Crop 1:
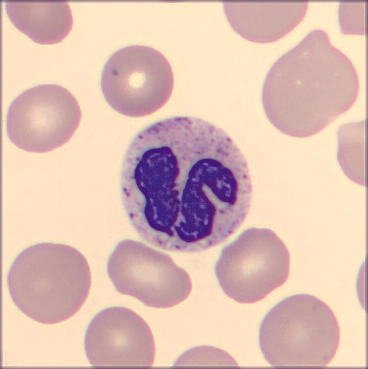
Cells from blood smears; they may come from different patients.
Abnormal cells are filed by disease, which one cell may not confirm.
Neutrophil.
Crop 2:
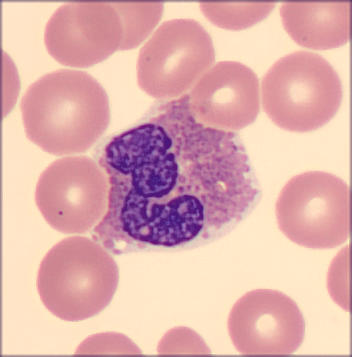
Eosinophil.
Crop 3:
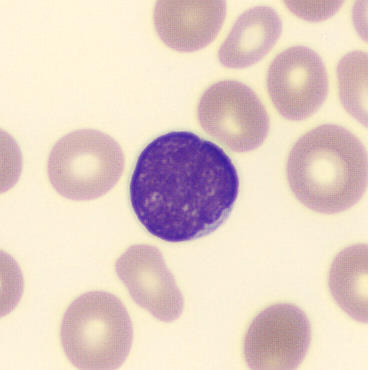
Mantle cell lymphoma cell.